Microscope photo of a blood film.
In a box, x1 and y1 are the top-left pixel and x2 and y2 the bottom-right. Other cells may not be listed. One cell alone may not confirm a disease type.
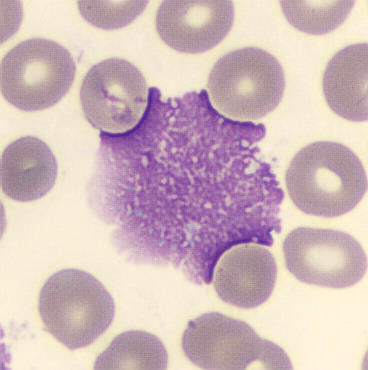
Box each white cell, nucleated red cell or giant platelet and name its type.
Lysed cell: x1=89 y1=84 x2=287 y2=288